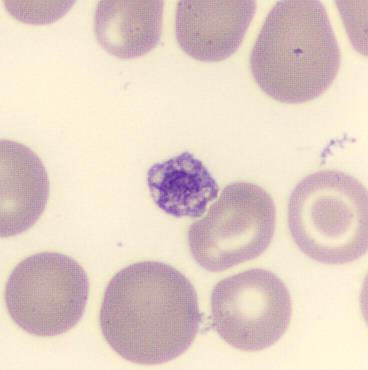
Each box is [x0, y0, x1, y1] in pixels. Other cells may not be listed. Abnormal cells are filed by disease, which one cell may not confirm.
Stained blood film.
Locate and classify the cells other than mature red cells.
Giant platelet: [142, 135, 234, 212]